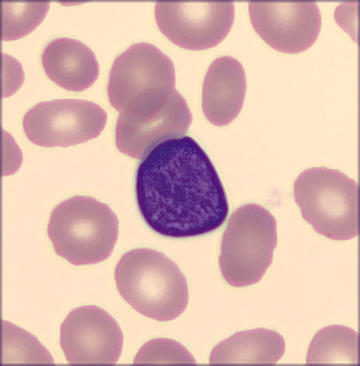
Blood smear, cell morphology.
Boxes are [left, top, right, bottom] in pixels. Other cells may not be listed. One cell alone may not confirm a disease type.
Lymphoblast: [132, 134, 229, 239]